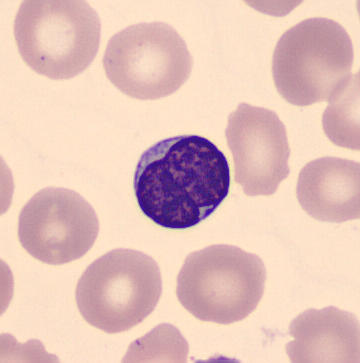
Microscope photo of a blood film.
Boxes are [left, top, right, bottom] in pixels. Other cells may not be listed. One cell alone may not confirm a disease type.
Chronic lymphocytic leukemia cell: [132, 131, 230, 230]
Chronic lymphocytic leukemia cell: [181, 353, 260, 362]